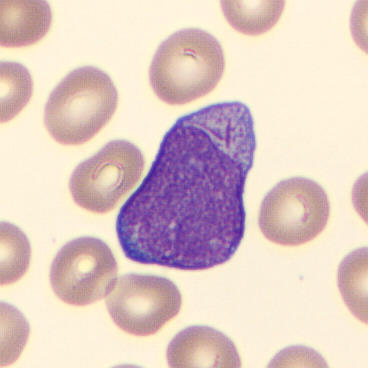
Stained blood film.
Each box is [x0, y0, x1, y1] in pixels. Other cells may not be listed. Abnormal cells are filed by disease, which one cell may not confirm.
[113, 100, 260, 274]: acute promyelocytic leukemia (AML-M3) cell